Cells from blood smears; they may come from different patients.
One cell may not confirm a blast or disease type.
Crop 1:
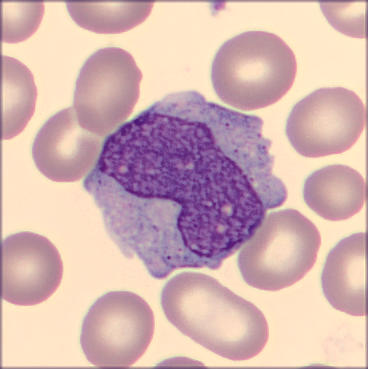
Monocyte.
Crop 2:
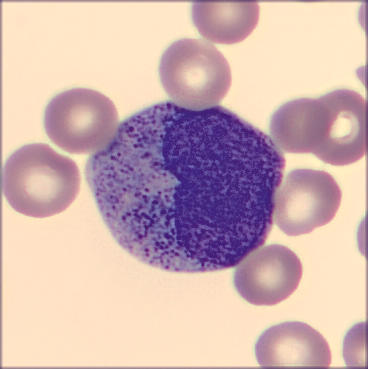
Myelocyte.
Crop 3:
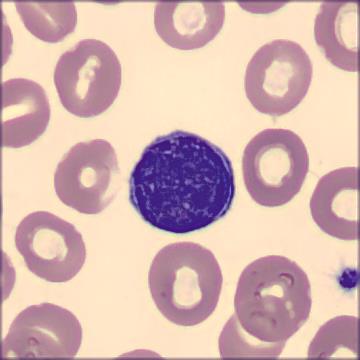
Lymphocyte.